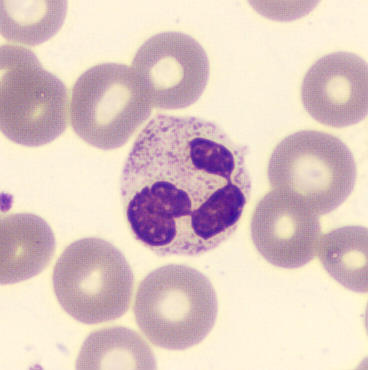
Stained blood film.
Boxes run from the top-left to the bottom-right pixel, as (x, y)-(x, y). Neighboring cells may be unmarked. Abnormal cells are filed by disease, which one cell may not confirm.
Neutrophil: (119, 112)-(254, 261)